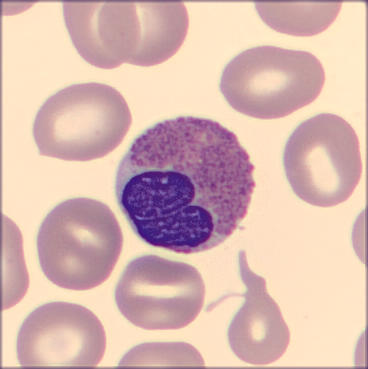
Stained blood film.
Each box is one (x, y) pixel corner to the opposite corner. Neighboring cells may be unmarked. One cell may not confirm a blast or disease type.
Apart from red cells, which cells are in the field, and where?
Eosinophil: (113, 115) to (255, 257)